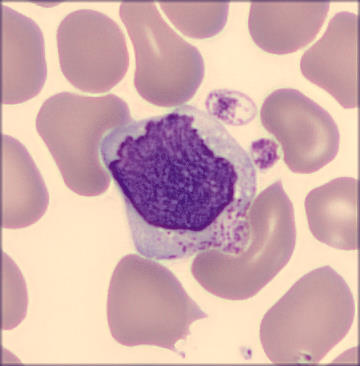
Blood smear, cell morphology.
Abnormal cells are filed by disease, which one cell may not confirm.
Large granular lymphocyte.